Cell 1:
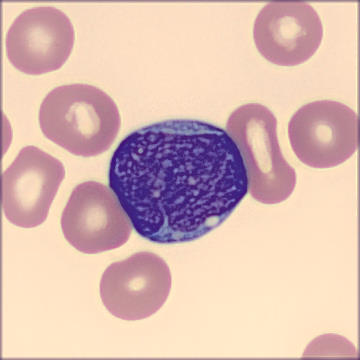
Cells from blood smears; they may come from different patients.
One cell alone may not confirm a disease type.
Undifferentiated blast.
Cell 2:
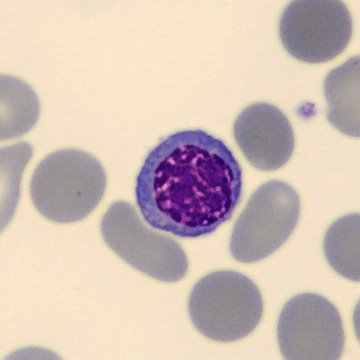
Erythroblast.
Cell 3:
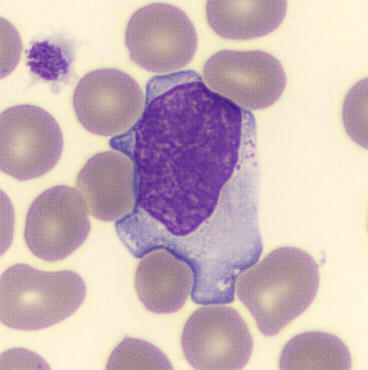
Hyperbasophilic/activated lymphocyte.
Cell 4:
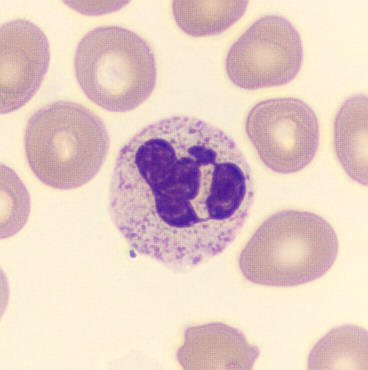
Neutrophil.